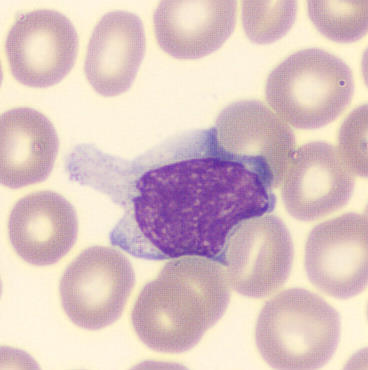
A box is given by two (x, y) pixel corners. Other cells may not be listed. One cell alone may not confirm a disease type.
Peripheral blood smear.
Hyperbasophilic/activated lymphocyte: (98, 130)-(262, 272)